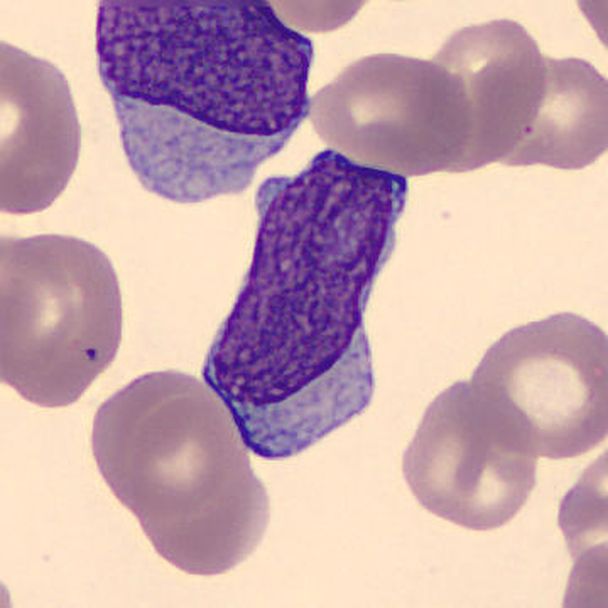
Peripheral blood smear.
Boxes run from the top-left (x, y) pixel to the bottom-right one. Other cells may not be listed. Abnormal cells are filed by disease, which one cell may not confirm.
Myeloblast: (96, 0) to (316, 207)
Myeloblast: (203, 148) to (410, 464)